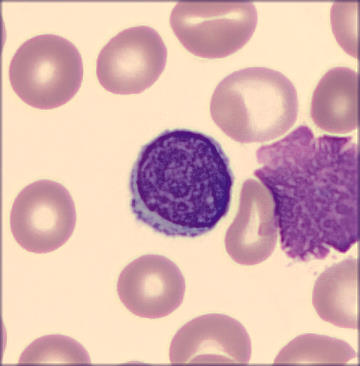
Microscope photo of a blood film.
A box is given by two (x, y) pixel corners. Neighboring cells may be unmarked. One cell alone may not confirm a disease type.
Chronic lymphocytic leukemia cell: (127, 125)-(234, 239)
Lysed cell: (257, 107)-(360, 256)